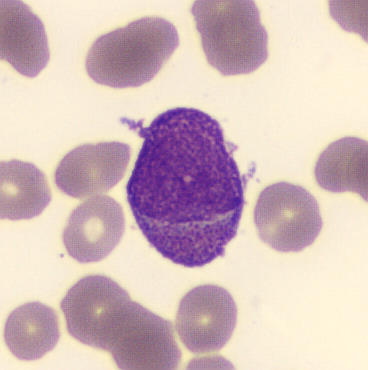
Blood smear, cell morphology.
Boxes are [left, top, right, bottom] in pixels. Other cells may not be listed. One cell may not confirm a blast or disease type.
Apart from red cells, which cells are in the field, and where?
Acute promyelocytic leukemia (AML-M3) cell: [125, 106, 249, 270]